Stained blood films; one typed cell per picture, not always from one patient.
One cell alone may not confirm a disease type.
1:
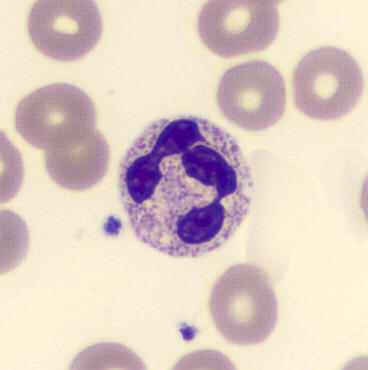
Neutrophil.
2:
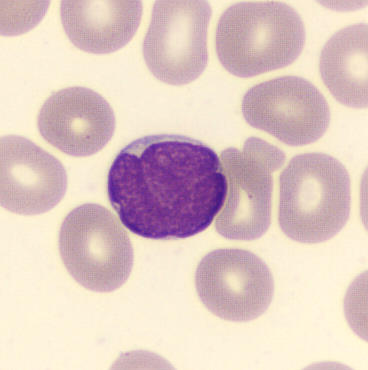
Mantle cell lymphoma cell.
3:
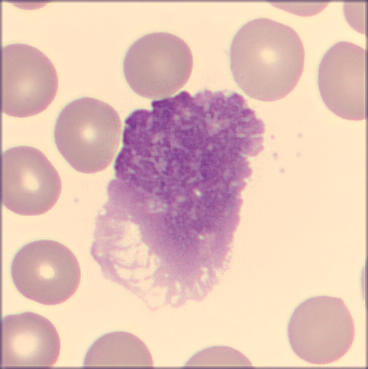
Lysed cell.